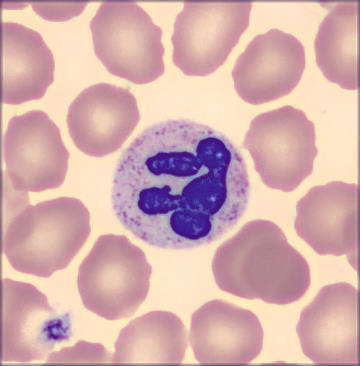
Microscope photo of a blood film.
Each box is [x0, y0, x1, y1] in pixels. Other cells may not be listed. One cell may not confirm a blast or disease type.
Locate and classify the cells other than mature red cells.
Neutrophil: [109, 117, 250, 254]